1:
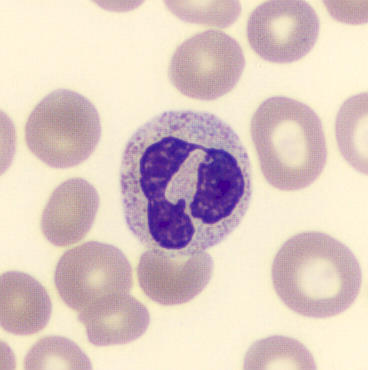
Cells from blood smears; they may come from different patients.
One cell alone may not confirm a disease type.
Neutrophil.
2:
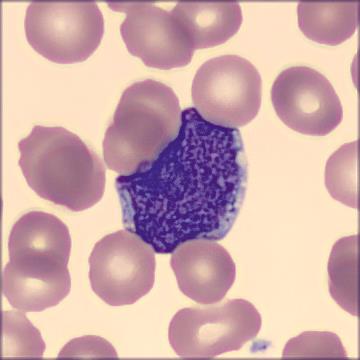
Lymphoblast.
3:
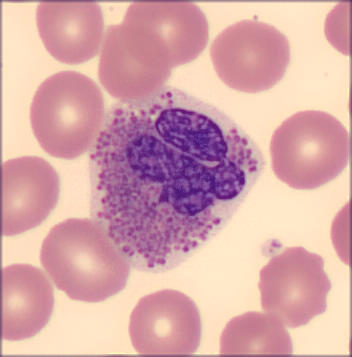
Eosinophil.